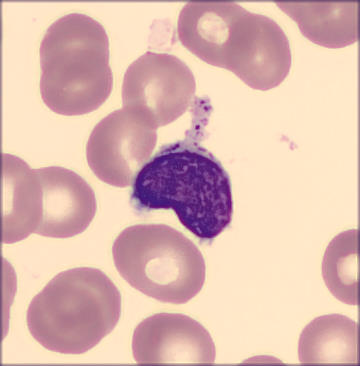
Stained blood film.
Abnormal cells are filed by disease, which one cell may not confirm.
Classified as a large granular lymphocyte.